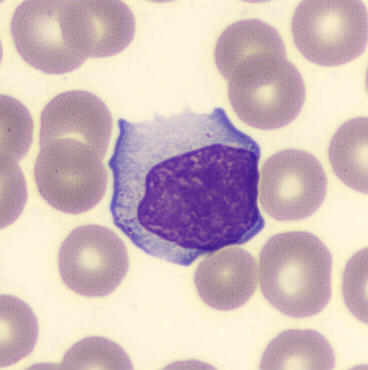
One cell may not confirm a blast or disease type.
Microscope photo of a blood film.
Hyperbasophilic/activated lymphocyte.